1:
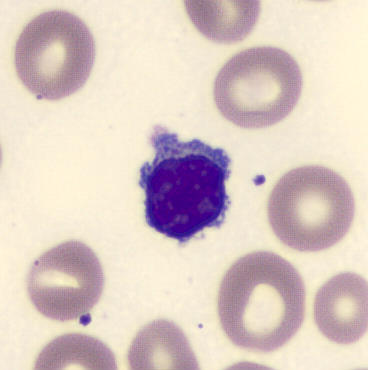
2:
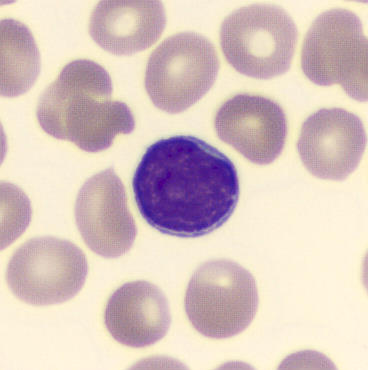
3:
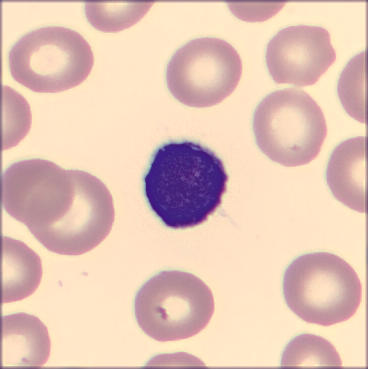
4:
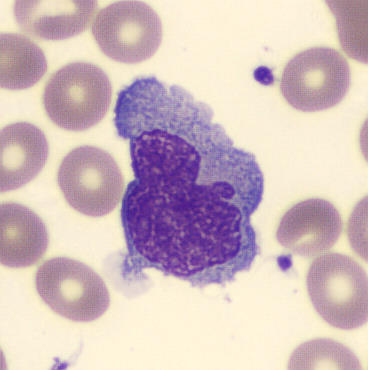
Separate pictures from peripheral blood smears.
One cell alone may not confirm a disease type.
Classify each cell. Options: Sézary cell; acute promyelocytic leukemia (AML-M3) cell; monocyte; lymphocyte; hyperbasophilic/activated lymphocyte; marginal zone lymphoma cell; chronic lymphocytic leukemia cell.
1: lymphocyte
2: marginal zone lymphoma cell
3: chronic lymphocytic leukemia cell
4: monocyte